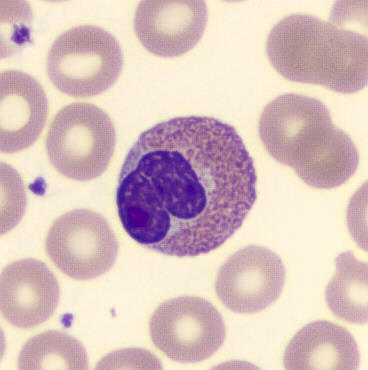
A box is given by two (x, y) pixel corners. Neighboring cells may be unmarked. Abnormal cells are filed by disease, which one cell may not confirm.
Microscope photo of a blood film.
Eosinophil: (113, 113)-(260, 262)